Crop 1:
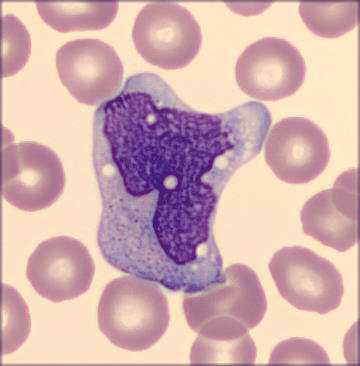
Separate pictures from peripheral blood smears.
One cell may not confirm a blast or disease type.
Monocyte.
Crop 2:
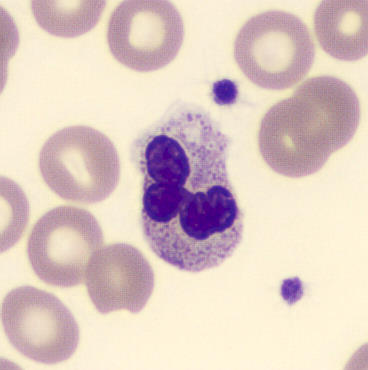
Neutrophil.
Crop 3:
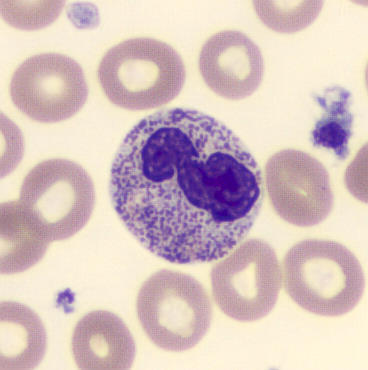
Neutrophil.
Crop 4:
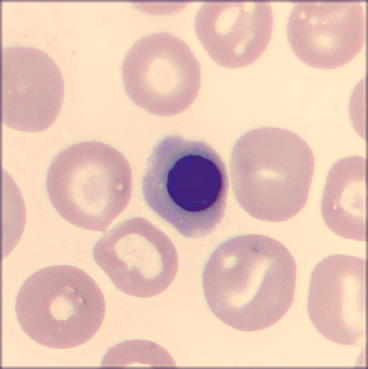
Erythroblast.
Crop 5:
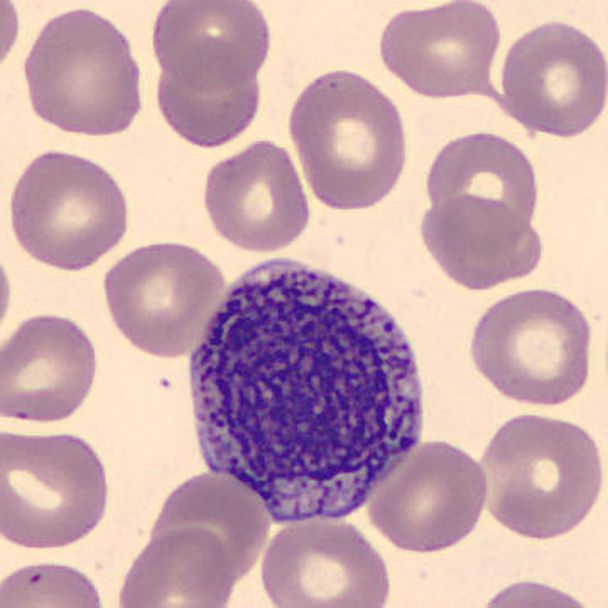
Myelocyte.
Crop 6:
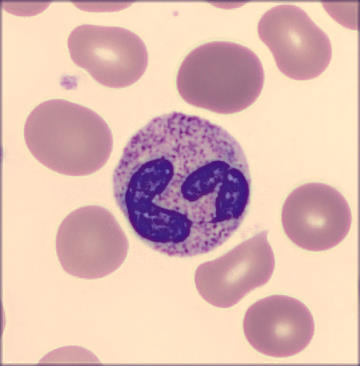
Neutrophil.
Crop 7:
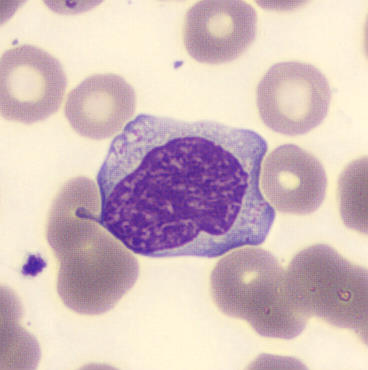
Hyperbasophilic/activated lymphocyte.
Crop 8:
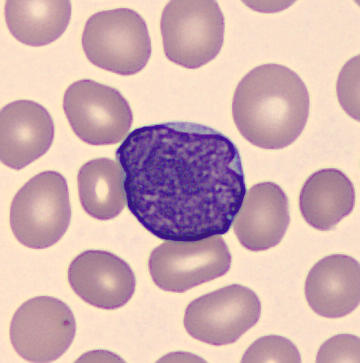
Lymphoblast.